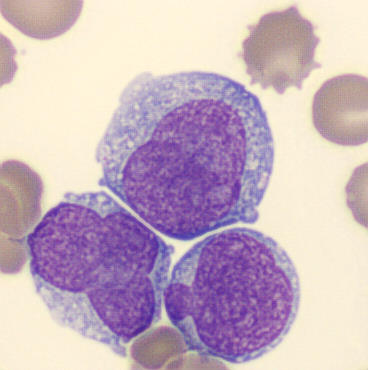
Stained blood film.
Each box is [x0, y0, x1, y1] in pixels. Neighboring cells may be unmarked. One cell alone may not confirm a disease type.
3 cells are marked: monoblast (3).
[8, 196, 136, 348]: monoblast
[93, 66, 277, 240]: monoblast
[173, 222, 282, 352]: monoblast